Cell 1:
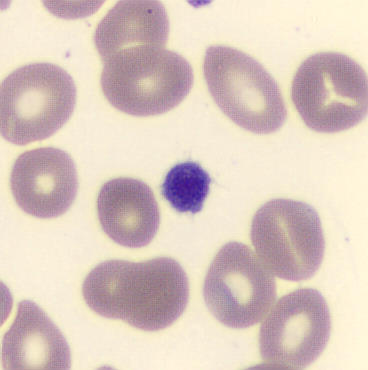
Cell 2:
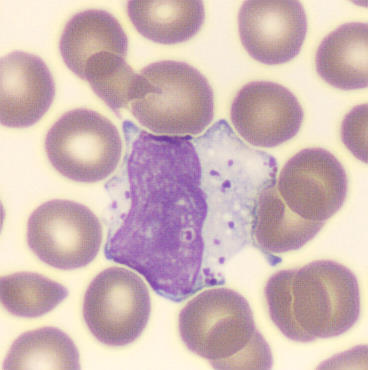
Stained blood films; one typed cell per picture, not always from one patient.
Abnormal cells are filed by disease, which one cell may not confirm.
Cell 1: giant platelet
Cell 2: large granular lymphocyte